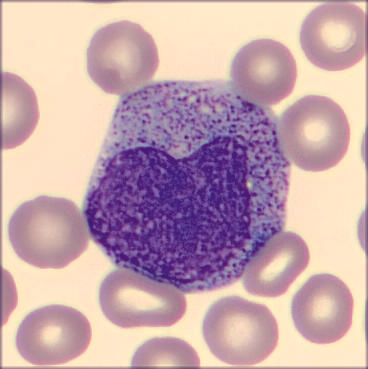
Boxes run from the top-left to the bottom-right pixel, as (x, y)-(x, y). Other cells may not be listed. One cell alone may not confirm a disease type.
Stained blood film.
Promyelocyte: (82, 77)-(290, 294)